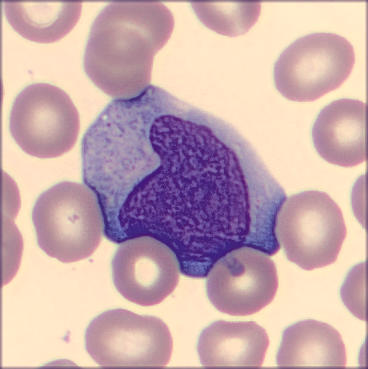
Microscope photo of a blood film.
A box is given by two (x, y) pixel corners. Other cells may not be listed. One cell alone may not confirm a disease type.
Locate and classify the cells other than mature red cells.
Hyperbasophilic/activated lymphocyte: (79, 83)-(282, 279)